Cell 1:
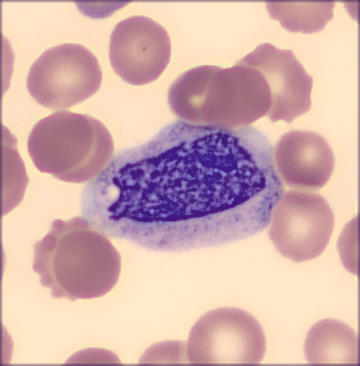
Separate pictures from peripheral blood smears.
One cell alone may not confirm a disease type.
Metamyelocyte.
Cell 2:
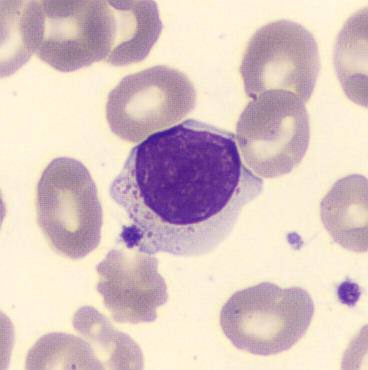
Large granular lymphocyte.
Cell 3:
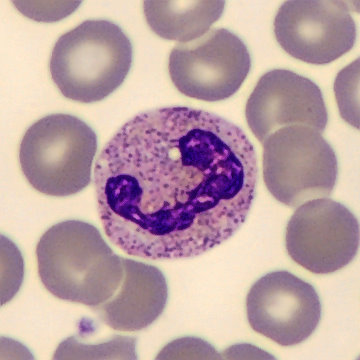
Neutrophil.
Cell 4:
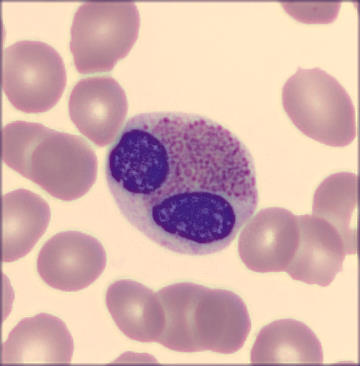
Eosinophil.
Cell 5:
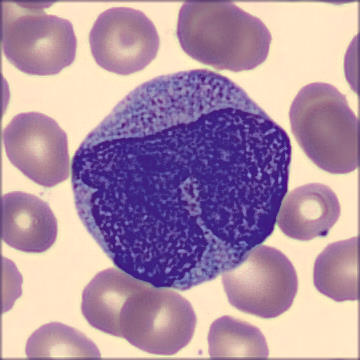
Acute promyelocytic leukemia (AML-M3) cell.
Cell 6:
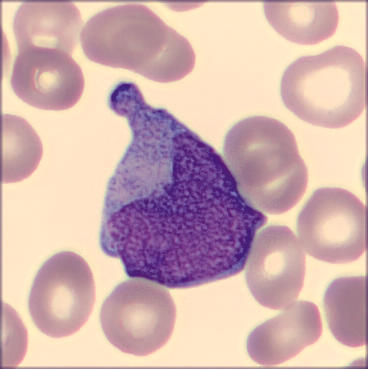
Acute promyelocytic leukemia (AML-M3) cell.